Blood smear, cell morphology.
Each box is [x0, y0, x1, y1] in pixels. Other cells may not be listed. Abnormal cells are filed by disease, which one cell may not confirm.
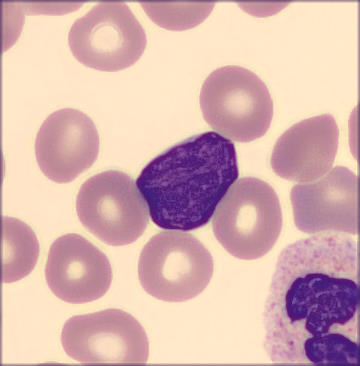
Follicular lymphoma cell: [136, 130, 238, 230]